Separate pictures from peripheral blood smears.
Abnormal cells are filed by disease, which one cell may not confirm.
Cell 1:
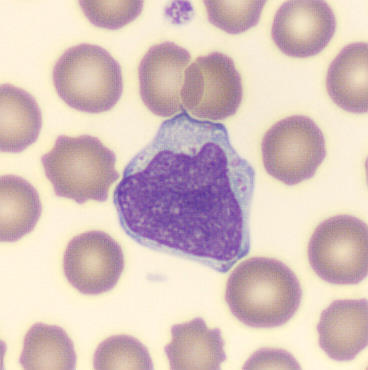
Large granular lymphocyte.
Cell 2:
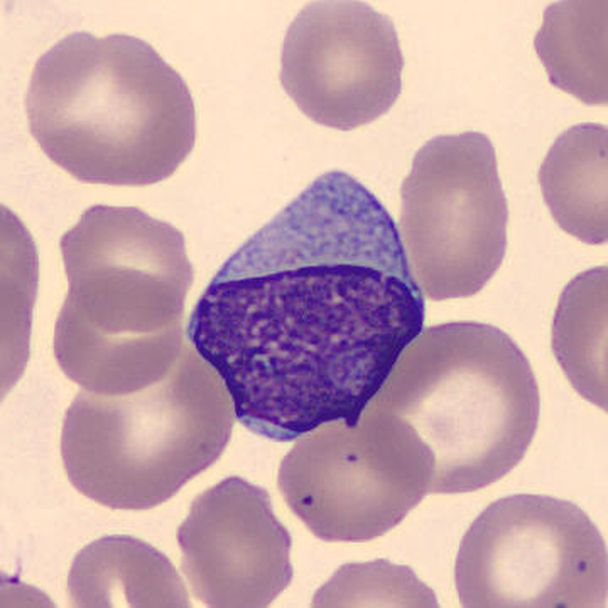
Myeloblast.